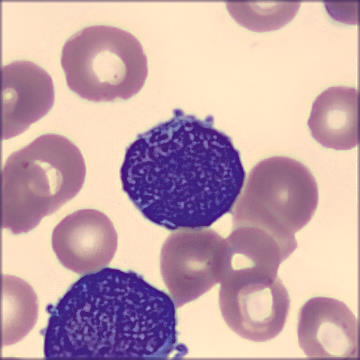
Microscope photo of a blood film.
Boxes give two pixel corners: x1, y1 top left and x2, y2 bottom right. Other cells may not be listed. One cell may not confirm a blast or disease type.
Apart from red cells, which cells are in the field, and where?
Undifferentiated blast: x1=10 y1=270 x2=192 y2=343
Undifferentiated blast: x1=119 y1=109 x2=245 y2=232